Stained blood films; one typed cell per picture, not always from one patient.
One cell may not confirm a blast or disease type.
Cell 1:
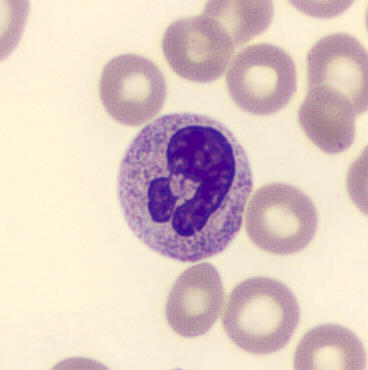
Neutrophil.
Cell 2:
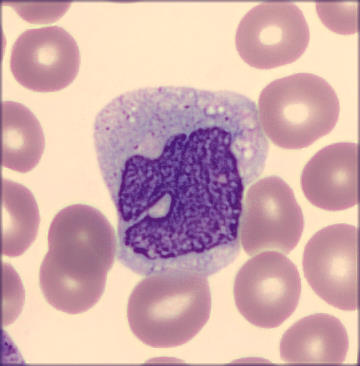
Monocyte.
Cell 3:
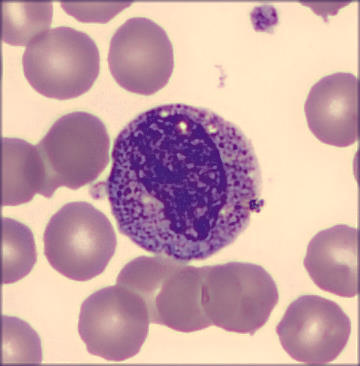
Myelocyte.
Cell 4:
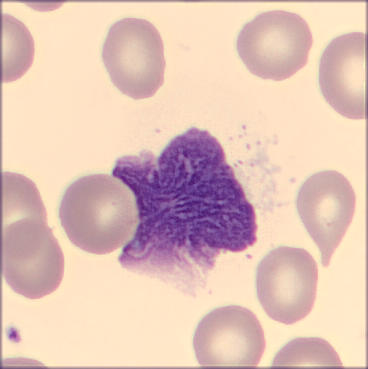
Lysed cell.
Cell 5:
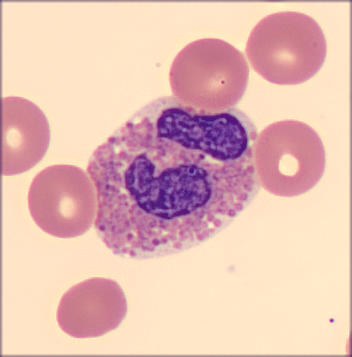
Eosinophil.
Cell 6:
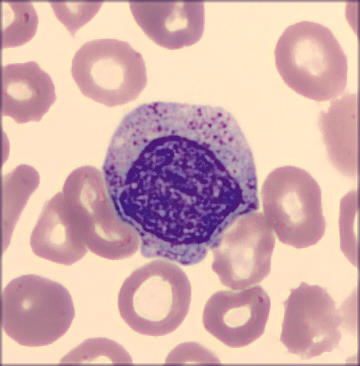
Myelocyte.
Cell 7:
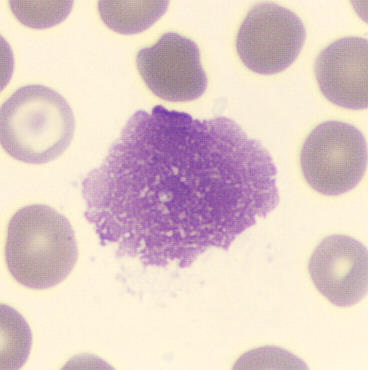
Lysed cell.
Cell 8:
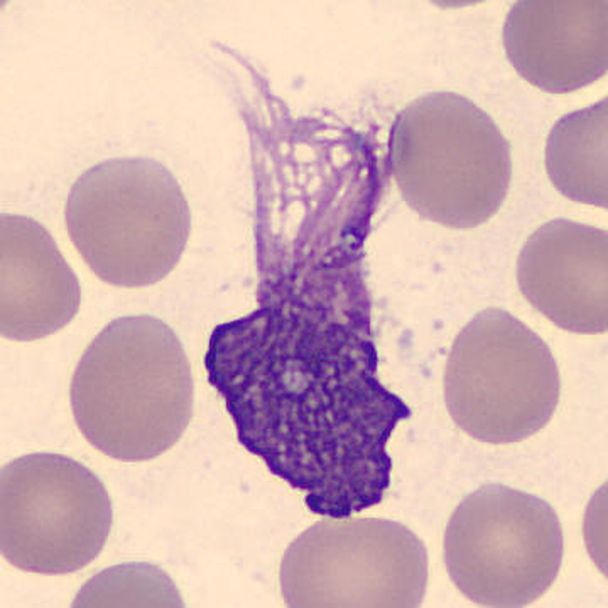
Lysed cell.